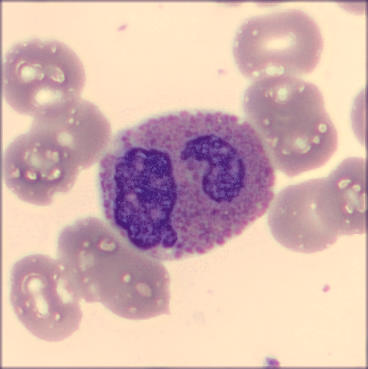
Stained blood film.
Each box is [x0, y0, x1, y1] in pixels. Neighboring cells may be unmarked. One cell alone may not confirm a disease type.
Eosinophil: [97, 105, 276, 260]